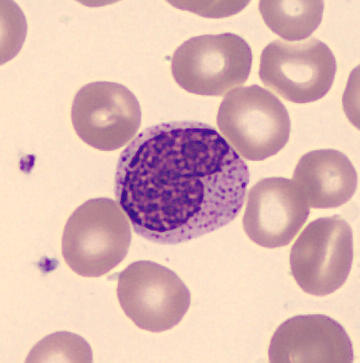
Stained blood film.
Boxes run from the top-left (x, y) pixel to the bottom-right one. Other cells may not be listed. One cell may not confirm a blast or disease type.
Metamyelocyte: (113, 117) to (250, 246)